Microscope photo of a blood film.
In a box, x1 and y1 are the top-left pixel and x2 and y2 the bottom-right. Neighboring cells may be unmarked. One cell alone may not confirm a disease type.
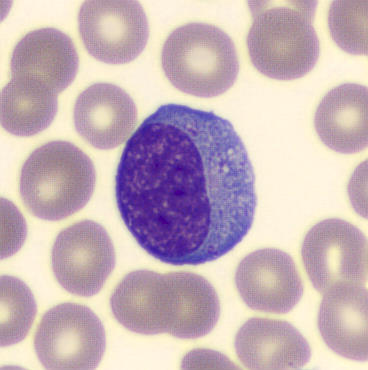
Hyperbasophilic/activated lymphocyte: x1=112 y1=101 x2=260 y2=268